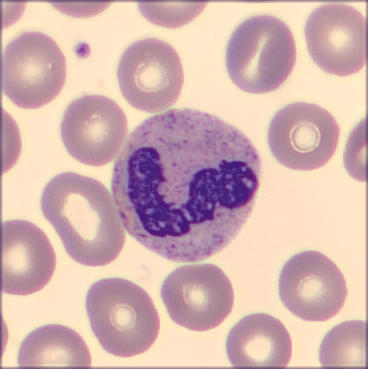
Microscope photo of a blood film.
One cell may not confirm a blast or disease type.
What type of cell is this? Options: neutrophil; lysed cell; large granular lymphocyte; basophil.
Neutrophil.